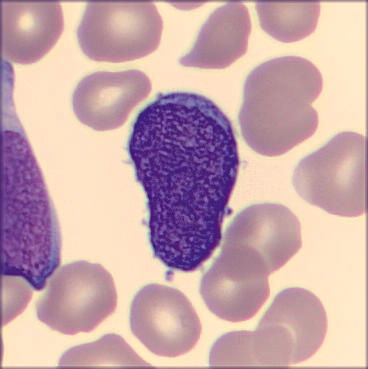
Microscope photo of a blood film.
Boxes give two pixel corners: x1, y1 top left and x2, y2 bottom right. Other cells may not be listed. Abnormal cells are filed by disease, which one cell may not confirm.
Undifferentiated blast: x1=125 y1=89 x2=241 y2=272